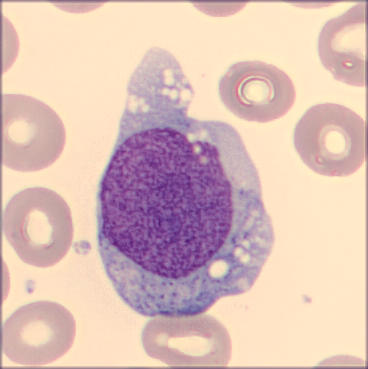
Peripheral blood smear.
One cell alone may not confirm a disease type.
Monoblast.